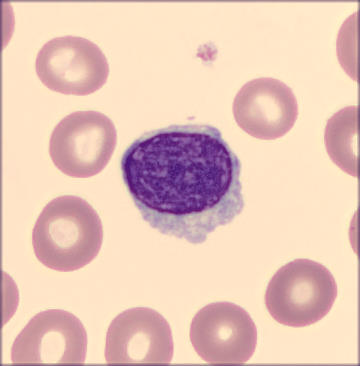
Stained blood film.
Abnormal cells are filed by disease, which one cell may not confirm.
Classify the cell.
The cell is a chronic lymphocytic leukemia cell.